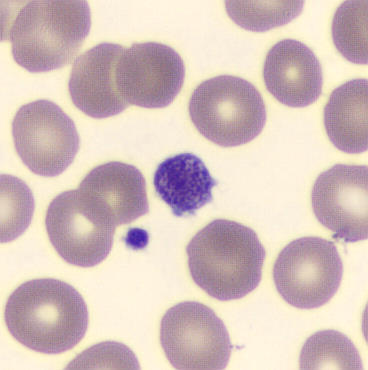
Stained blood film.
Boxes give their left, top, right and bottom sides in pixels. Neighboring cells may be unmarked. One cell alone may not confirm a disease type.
Giant platelet: left=151, top=152, right=221, bottom=217